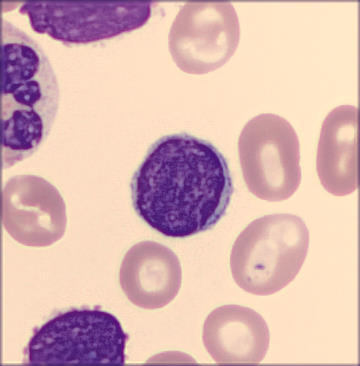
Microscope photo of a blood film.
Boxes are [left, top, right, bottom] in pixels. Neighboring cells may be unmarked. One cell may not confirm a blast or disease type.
[15, 0, 170, 47]: chronic lymphocytic leukemia cell
[129, 132, 234, 239]: chronic lymphocytic leukemia cell